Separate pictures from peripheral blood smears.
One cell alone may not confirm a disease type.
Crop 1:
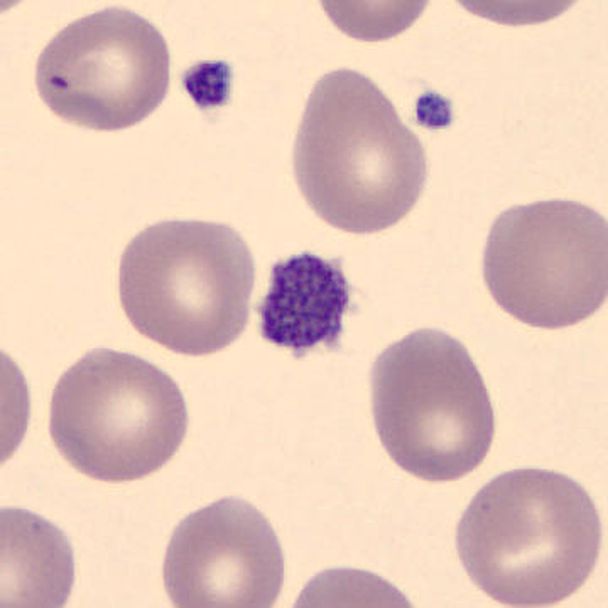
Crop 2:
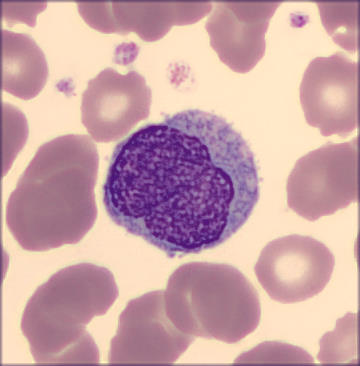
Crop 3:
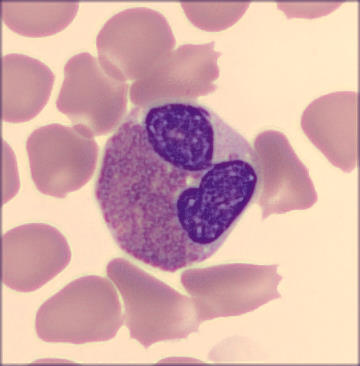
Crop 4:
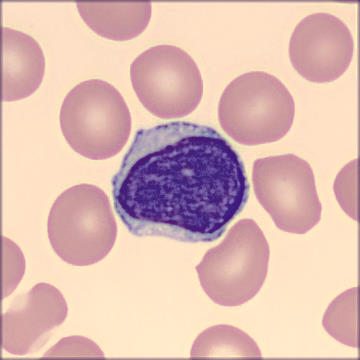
Crop 1: giant platelet
Crop 2: monocyte
Crop 3: eosinophil
Crop 4: chronic lymphocytic leukemia cell